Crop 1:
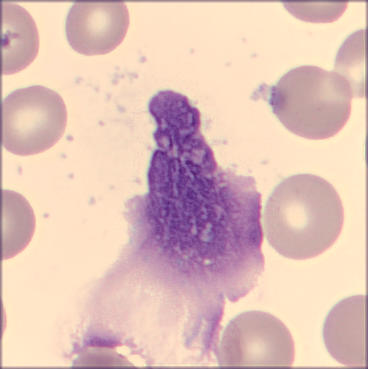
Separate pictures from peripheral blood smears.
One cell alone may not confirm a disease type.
Lysed cell.
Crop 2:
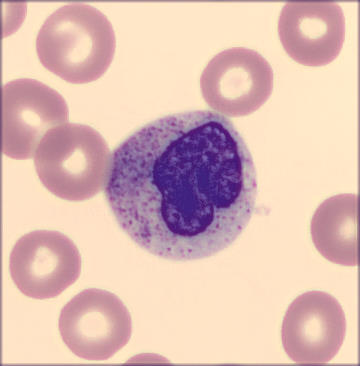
Neutrophil.
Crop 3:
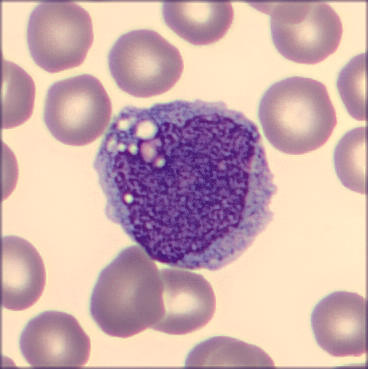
Monocyte.
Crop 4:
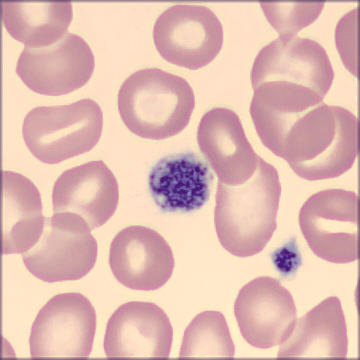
Giant platelet.